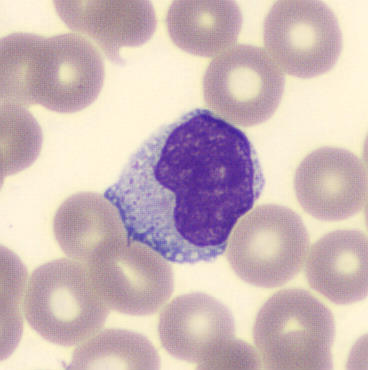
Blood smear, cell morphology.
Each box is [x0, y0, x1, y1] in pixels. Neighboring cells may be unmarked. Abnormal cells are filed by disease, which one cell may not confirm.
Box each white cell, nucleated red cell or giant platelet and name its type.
Hyperbasophilic/activated lymphocyte: [105, 107, 266, 266]